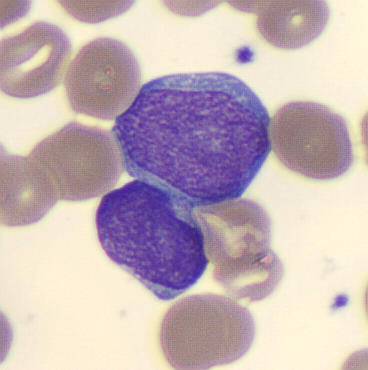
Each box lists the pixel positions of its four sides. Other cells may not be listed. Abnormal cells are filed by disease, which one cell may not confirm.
Microscope photo of a blood film.
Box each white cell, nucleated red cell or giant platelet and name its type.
Undifferentiated blast: left=92, top=178, right=210, bottom=303
Myeloblast: left=113, top=68, right=274, bottom=207